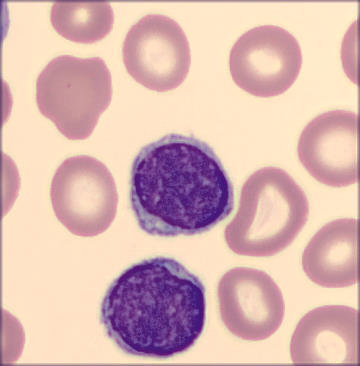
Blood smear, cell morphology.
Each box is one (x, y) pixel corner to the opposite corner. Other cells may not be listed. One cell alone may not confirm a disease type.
(98, 251) to (207, 360): chronic lymphocytic leukemia cell
(126, 131) to (234, 239): chronic lymphocytic leukemia cell